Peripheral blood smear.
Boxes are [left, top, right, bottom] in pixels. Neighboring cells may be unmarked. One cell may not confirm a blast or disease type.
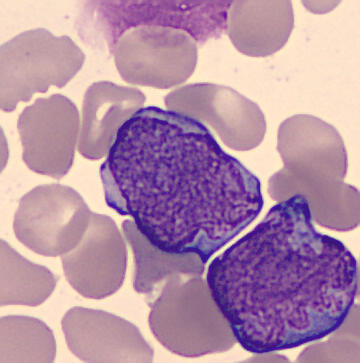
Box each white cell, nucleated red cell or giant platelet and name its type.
Myeloblast: [98, 102, 261, 288]
Myeloblast: [204, 189, 357, 354]